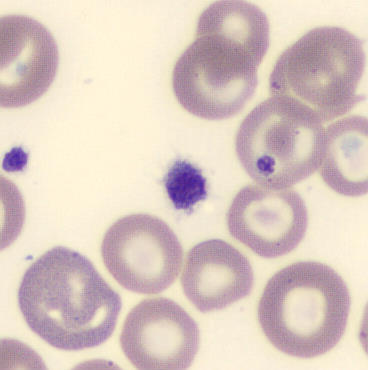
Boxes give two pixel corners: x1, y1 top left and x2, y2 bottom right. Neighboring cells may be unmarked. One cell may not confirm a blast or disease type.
Stained blood film.
Giant platelet: x1=157 y1=145 x2=220 y2=217